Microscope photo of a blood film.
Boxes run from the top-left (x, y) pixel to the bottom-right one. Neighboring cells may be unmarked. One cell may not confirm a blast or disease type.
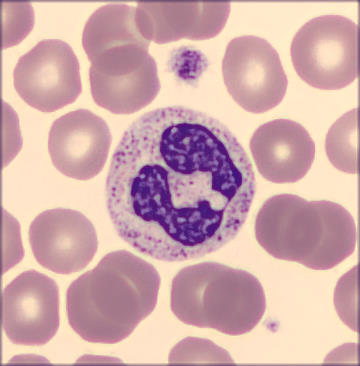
(104, 105) to (255, 263): neutrophil